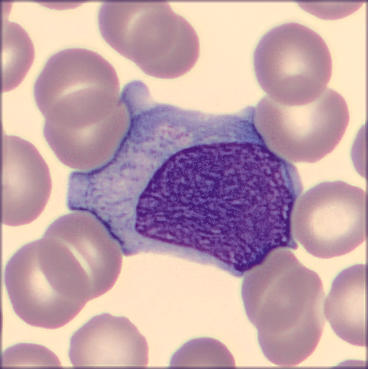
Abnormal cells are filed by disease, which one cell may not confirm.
Microscope photo of a blood film.
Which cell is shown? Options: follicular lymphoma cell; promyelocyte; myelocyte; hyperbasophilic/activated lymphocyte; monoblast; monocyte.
This is a hyperbasophilic/activated lymphocyte.